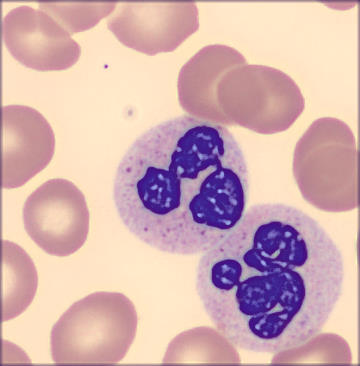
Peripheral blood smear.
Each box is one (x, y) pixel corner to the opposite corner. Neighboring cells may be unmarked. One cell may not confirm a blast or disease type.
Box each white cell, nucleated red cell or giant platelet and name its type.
Neutrophil: (111, 115) to (250, 258)
Neutrophil: (193, 202) to (345, 356)